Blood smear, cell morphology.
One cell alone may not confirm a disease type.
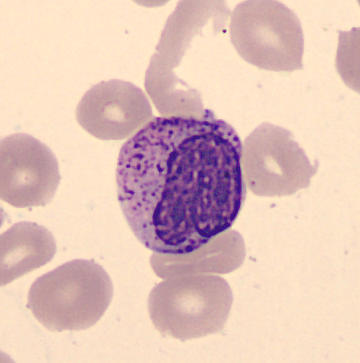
Myelocyte.